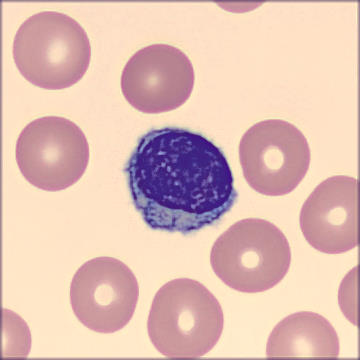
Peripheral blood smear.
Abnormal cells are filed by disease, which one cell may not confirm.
This is a chronic lymphocytic leukemia cell.